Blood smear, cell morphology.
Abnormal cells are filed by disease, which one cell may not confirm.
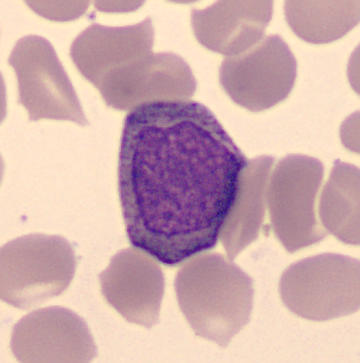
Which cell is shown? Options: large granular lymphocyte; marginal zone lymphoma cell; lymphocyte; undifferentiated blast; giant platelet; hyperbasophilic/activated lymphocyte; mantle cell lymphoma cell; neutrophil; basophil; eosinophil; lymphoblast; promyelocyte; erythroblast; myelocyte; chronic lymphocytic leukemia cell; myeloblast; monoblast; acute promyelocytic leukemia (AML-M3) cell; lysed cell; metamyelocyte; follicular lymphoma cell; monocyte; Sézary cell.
This is a myelocyte.